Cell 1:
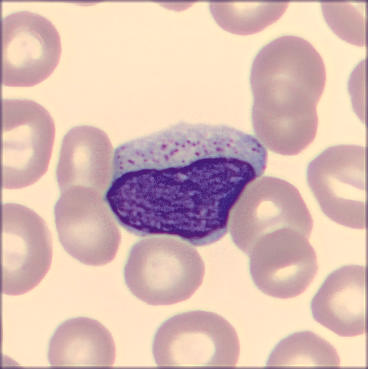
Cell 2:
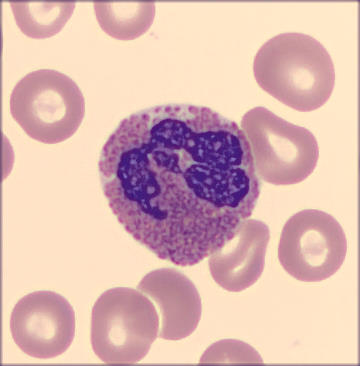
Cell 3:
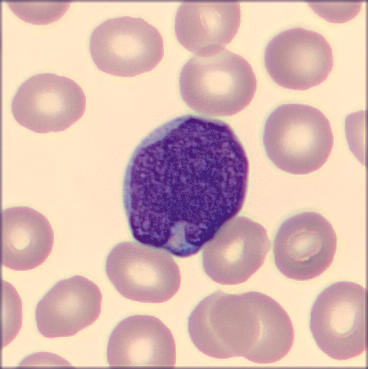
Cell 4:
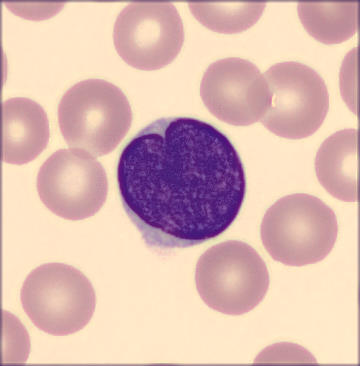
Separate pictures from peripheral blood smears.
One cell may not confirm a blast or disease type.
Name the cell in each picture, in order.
Cell 1: large granular lymphocyte
Cell 2: eosinophil
Cell 3: lymphoblast
Cell 4: Sézary cell